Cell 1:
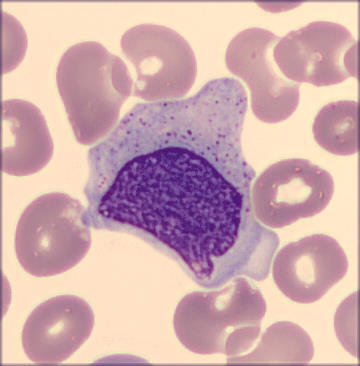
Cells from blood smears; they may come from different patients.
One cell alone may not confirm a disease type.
Monocyte.
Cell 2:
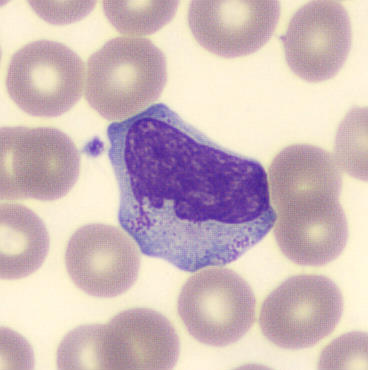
Hyperbasophilic/activated lymphocyte.
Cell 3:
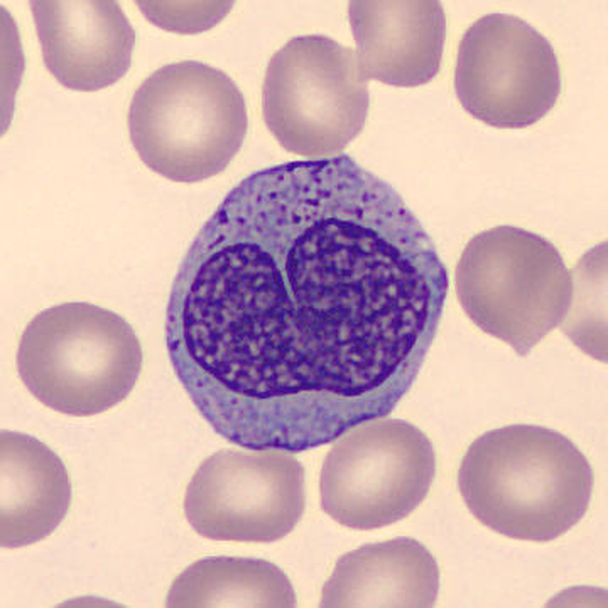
Monocyte.
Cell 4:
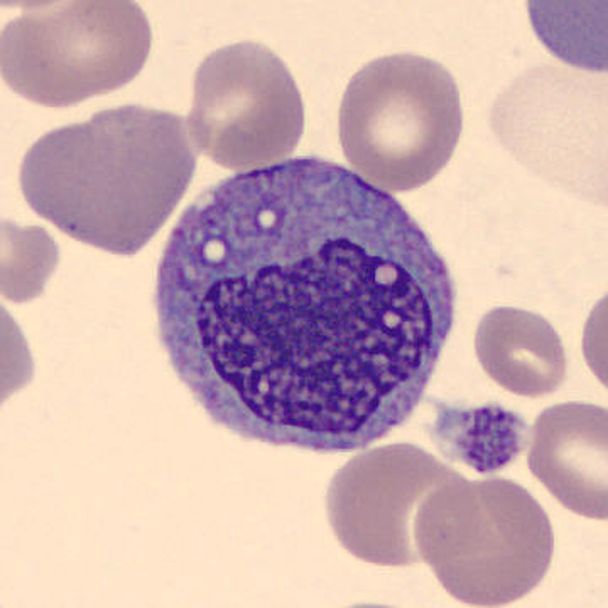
Monocyte.